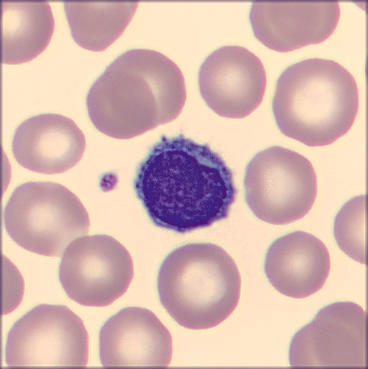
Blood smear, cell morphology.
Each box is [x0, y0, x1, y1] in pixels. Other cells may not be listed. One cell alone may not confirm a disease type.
[132, 134, 237, 234]: lymphocyte